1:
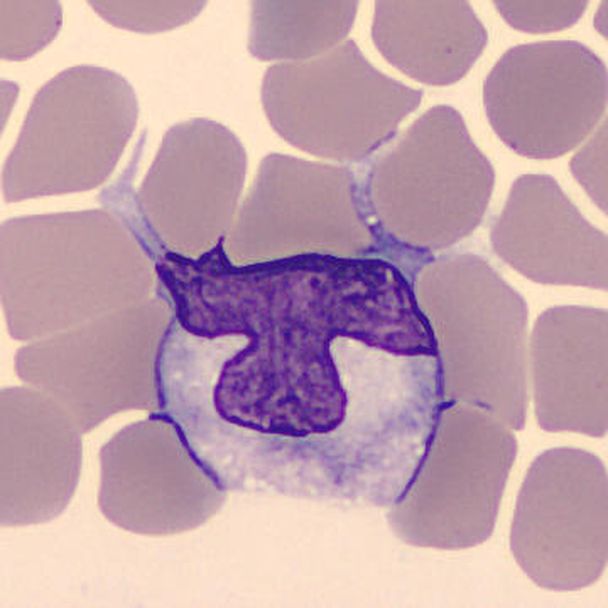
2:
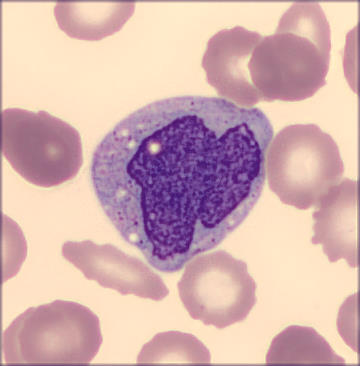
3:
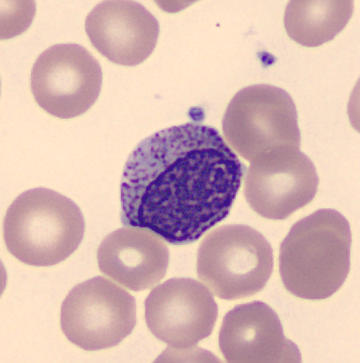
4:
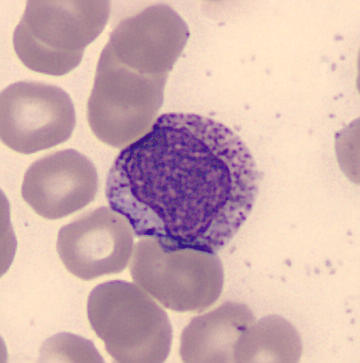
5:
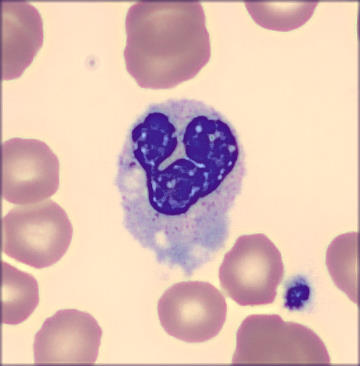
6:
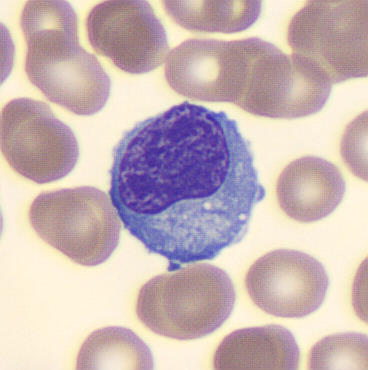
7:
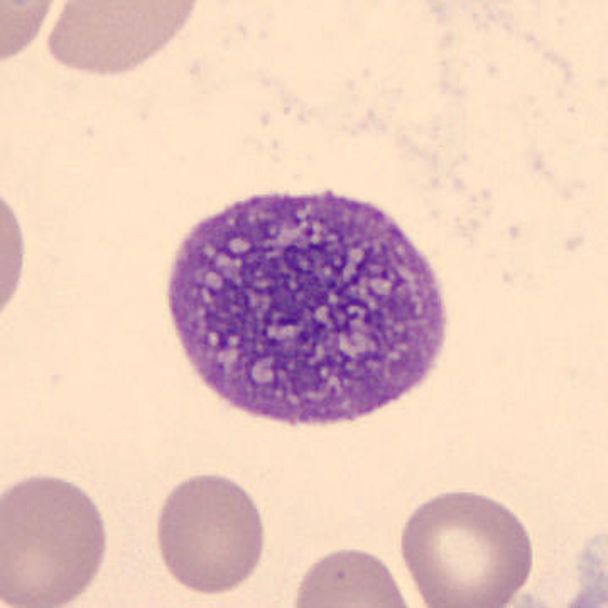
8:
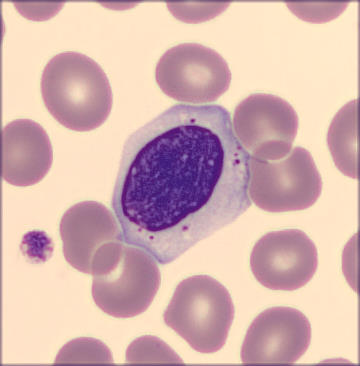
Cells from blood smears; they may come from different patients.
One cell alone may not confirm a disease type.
1: hyperbasophilic/activated lymphocyte
2: monocyte
3: myelocyte
4: myelocyte
5: neutrophil
6: hyperbasophilic/activated lymphocyte
7: lysed cell
8: large granular lymphocyte